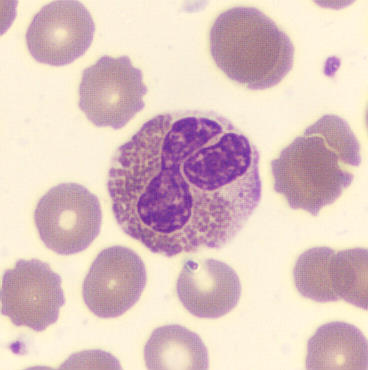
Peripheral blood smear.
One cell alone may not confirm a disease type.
Cell type: eosinophil.